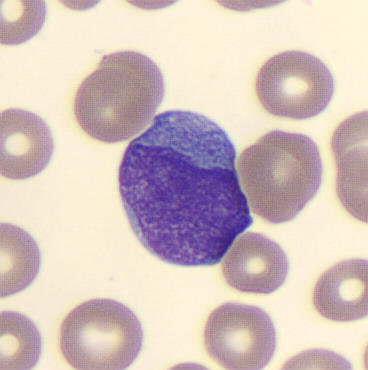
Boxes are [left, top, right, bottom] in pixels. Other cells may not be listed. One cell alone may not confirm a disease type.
Microscope photo of a blood film.
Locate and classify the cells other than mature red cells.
Myeloblast: [113, 108, 253, 268]